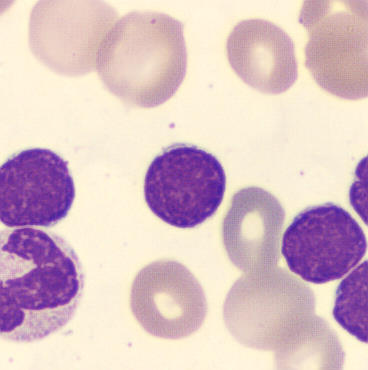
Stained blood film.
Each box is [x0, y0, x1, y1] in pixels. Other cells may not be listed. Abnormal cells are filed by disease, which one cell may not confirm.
[0, 140, 74, 222]: follicular lymphoma cell
[0, 231, 79, 330]: neutrophil
[142, 141, 227, 229]: follicular lymphoma cell
[279, 210, 354, 285]: follicular lymphoma cell
4 cells are marked: follicular lymphoma cell (3) and neutrophil (1).